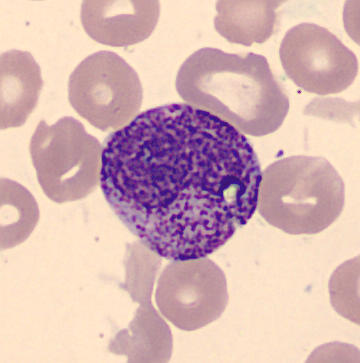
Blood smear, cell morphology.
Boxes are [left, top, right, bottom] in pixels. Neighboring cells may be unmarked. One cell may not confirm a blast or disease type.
Promyelocyte: [98, 99, 262, 260]